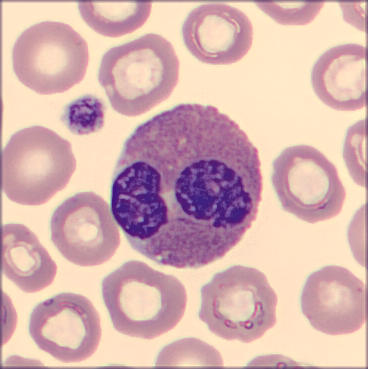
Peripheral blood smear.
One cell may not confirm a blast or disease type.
Cell type: eosinophil.